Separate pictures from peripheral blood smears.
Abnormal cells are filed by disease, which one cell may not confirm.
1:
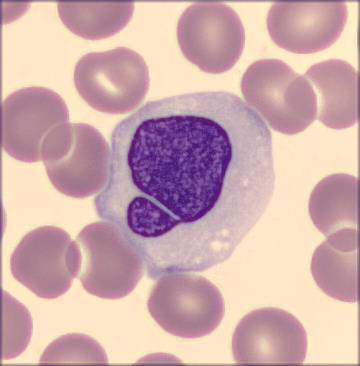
Monocyte.
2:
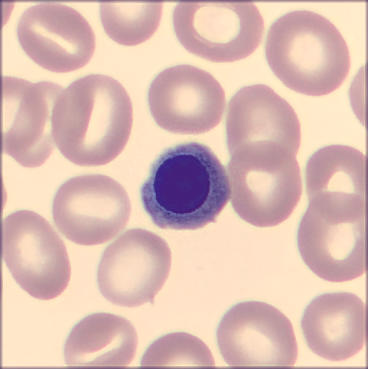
Erythroblast.